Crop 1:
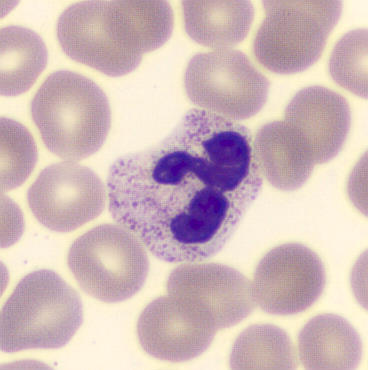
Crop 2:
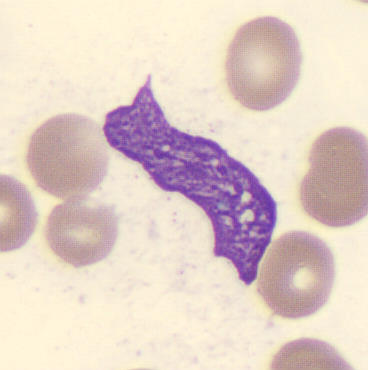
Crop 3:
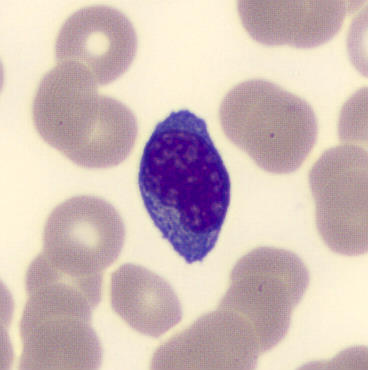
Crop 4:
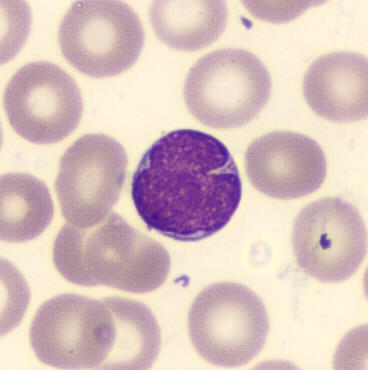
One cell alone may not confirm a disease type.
Separate pictures from peripheral blood smears.
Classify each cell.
Crop 1: neutrophil
Crop 2: lysed cell
Crop 3: hyperbasophilic/activated lymphocyte
Crop 4: mantle cell lymphoma cell